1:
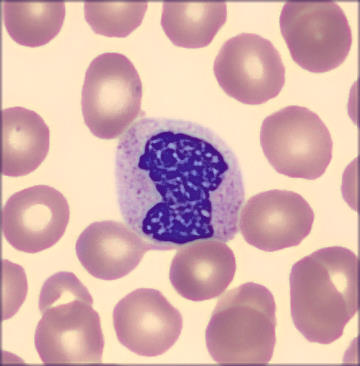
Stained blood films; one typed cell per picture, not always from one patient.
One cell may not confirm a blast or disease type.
Neutrophil.
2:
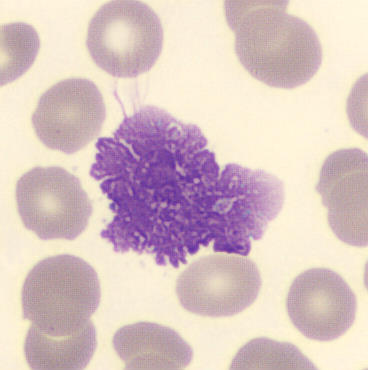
Lysed cell.